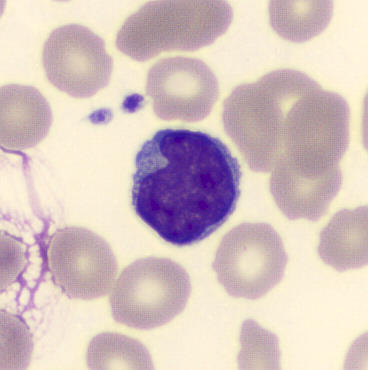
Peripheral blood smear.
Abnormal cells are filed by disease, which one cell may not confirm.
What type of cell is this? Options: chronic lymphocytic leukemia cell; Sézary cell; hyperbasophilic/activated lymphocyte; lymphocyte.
Chronic lymphocytic leukemia cell.